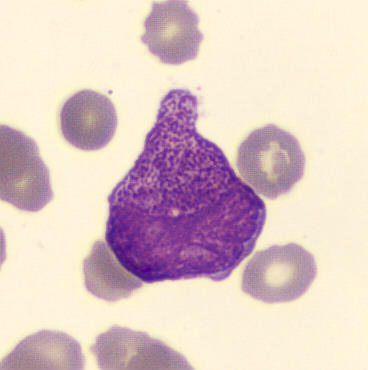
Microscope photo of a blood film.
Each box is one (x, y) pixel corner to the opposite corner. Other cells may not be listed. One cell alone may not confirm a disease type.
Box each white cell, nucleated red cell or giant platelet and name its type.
Acute promyelocytic leukemia (AML-M3) cell: (97, 118) to (266, 286)